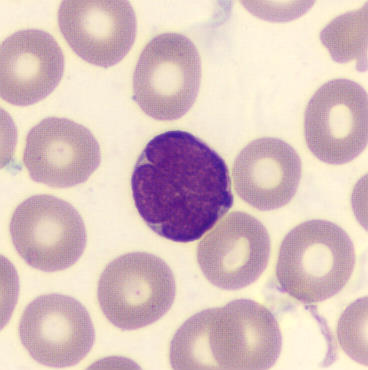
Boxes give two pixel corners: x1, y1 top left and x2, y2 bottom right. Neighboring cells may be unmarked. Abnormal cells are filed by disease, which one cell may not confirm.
Blood smear, cell morphology.
Mantle cell lymphoma cell: x1=128 y1=127 x2=232 y2=244